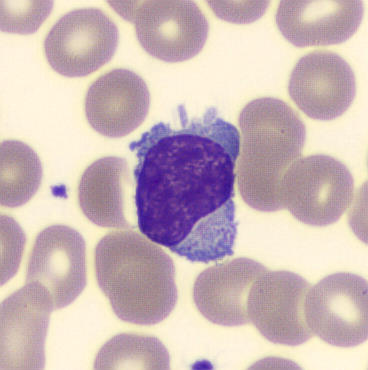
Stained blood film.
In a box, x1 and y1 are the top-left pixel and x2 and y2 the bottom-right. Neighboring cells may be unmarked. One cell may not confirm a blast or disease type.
Hyperbasophilic/activated lymphocyte: x1=130 y1=107 x2=242 y2=266